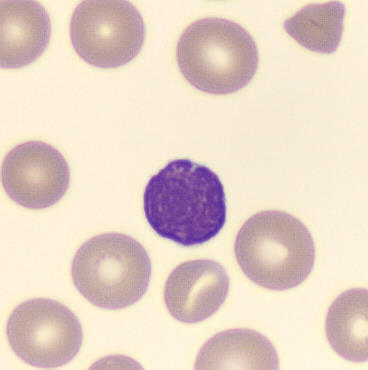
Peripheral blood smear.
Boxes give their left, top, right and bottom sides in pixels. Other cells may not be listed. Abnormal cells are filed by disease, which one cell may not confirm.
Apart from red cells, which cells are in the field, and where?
Follicular lymphoma cell: left=140, top=156, right=229, bottom=247